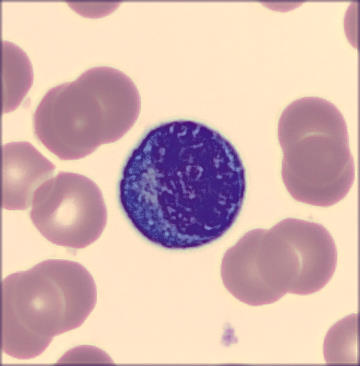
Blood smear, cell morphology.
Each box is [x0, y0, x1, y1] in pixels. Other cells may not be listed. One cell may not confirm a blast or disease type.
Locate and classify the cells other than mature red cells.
Hyperbasophilic/activated lymphocyte: [115, 117, 250, 253]